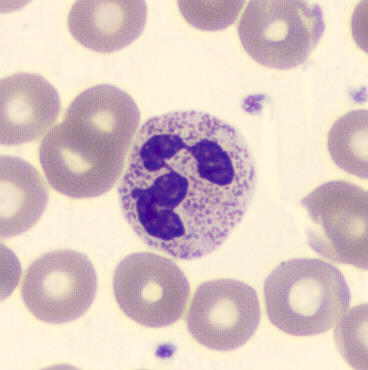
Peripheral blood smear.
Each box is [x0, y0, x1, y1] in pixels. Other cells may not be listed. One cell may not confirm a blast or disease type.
[117, 107, 259, 262]: neutrophil